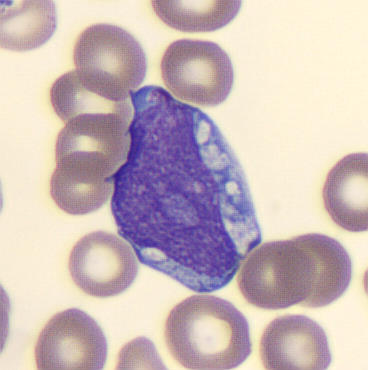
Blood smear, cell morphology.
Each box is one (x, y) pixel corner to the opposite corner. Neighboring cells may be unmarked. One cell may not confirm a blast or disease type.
Myeloblast: (103, 82) to (263, 298)